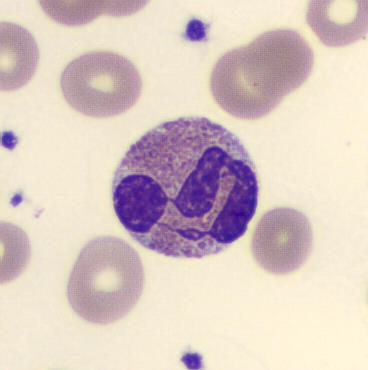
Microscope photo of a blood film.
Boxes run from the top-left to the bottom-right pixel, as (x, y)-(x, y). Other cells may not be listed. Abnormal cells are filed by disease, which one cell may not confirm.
Eosinophil: (109, 115)-(262, 262)